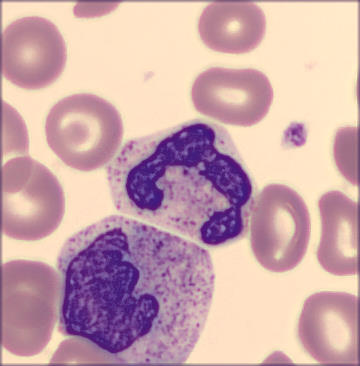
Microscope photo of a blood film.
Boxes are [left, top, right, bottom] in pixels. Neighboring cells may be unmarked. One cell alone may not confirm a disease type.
Neutrophil: [106, 119, 254, 247]